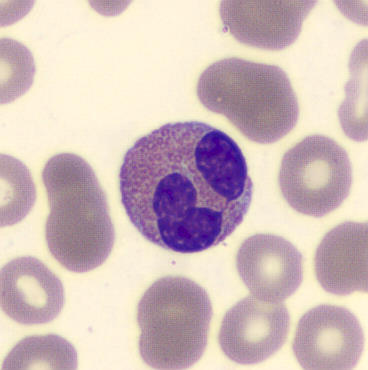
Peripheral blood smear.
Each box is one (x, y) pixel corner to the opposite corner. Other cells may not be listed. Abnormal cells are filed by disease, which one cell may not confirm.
Eosinophil: (115, 118) to (256, 257)